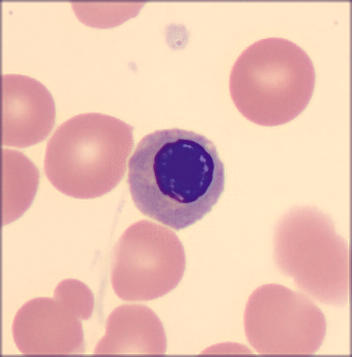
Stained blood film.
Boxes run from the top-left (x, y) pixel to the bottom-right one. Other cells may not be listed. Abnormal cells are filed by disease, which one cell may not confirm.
Erythroblast: (128, 126) to (226, 229)